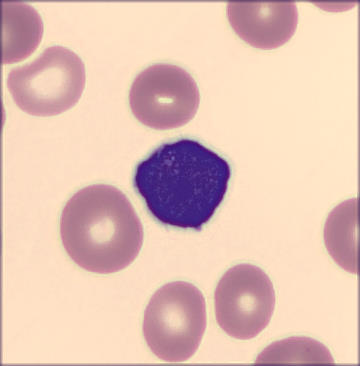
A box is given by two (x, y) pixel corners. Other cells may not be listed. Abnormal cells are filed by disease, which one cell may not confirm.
Stained blood film.
(132, 134)-(232, 230): lymphoblast